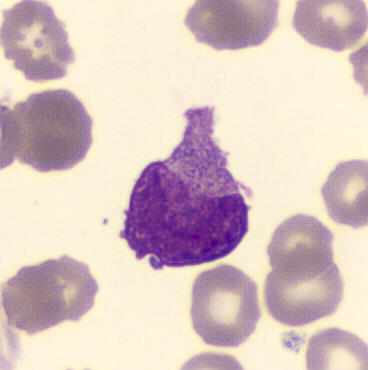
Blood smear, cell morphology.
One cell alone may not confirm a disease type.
Cell type: acute promyelocytic leukemia (AML-M3) cell.